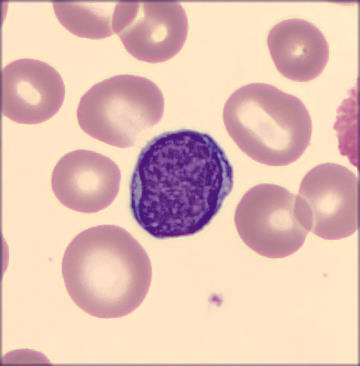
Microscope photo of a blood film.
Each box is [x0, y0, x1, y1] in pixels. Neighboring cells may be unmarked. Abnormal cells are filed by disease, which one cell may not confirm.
[127, 126, 234, 238]: chronic lymphocytic leukemia cell
[333, 65, 358, 179]: lysed cell